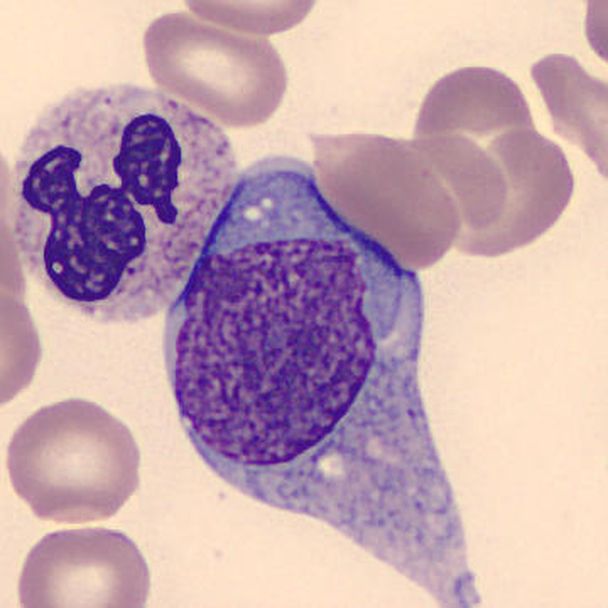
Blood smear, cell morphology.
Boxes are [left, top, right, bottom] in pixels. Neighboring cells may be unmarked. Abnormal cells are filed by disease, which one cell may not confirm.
[4, 79, 240, 329]: neutrophil
[152, 128, 476, 484]: monoblast